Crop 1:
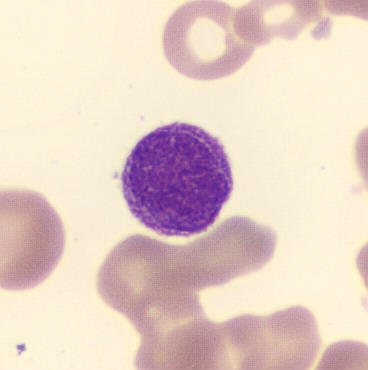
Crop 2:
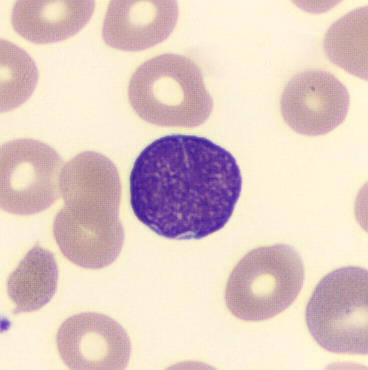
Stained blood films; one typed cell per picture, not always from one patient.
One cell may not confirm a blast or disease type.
Crop 1: acute promyelocytic leukemia (AML-M3) cell
Crop 2: mantle cell lymphoma cell